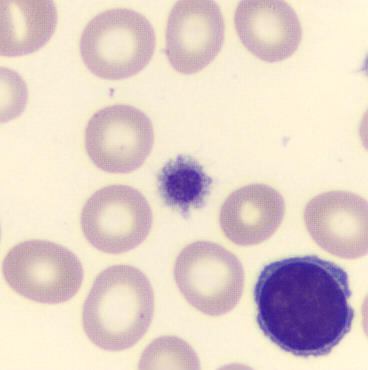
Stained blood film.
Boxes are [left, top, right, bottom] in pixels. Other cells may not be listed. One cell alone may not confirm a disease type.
[131, 127, 233, 236]: giant platelet